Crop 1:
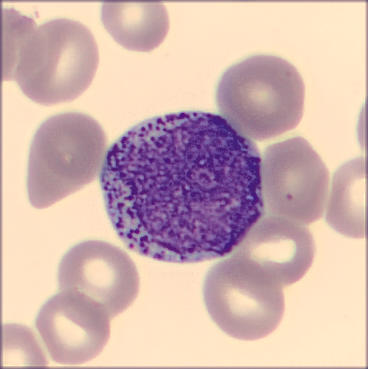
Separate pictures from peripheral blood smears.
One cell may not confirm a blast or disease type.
Myeloblast.
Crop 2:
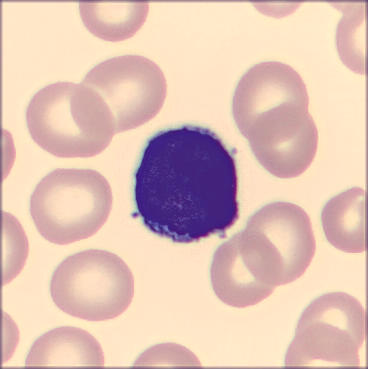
Sézary cell.